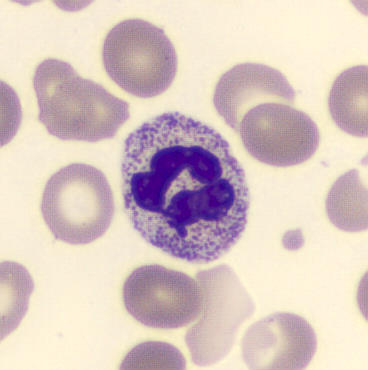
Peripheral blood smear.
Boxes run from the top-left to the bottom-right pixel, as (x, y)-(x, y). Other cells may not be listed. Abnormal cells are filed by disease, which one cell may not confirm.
(119, 109)-(254, 266): neutrophil